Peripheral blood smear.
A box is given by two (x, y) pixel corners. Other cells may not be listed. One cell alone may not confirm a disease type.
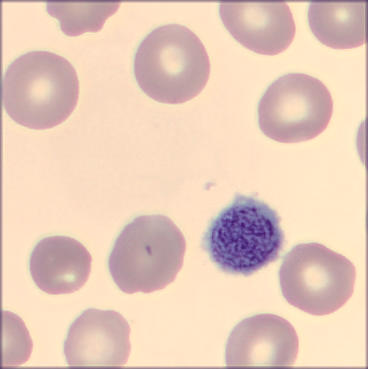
Giant platelet: (202, 195)-(286, 275)